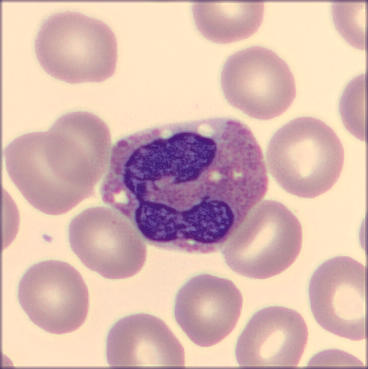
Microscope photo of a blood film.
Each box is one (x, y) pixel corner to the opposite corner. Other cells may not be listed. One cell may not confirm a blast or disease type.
Eosinophil: (101, 115) to (268, 256)